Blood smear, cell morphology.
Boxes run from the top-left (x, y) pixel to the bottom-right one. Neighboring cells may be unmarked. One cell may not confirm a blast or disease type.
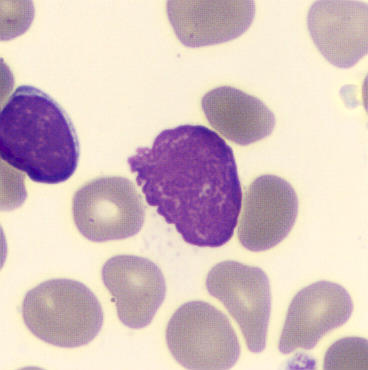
(0, 80) to (75, 184): chronic lymphocytic leukemia cell
(128, 121) to (244, 249): lysed cell